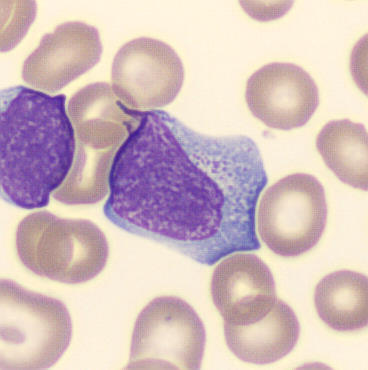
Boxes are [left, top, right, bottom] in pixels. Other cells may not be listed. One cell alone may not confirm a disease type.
Stained blood film.
[0, 48, 74, 219]: lymphocyte
[97, 106, 270, 268]: hyperbasophilic/activated lymphocyte